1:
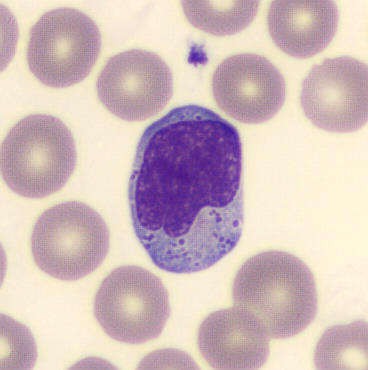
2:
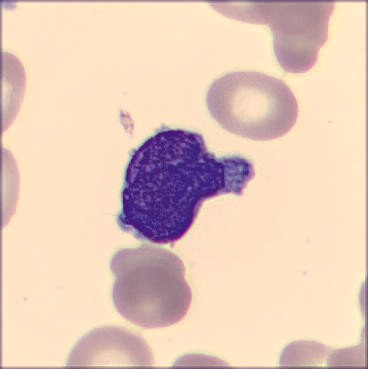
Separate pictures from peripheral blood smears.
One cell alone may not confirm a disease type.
1: large granular lymphocyte
2: acute promyelocytic leukemia (AML-M3) cell